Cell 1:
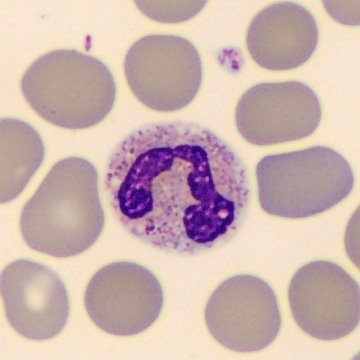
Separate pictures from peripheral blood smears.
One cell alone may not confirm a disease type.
Neutrophil.
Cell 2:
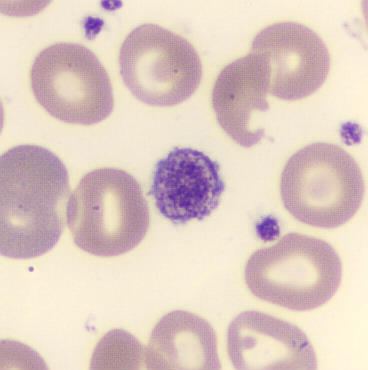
Giant platelet.